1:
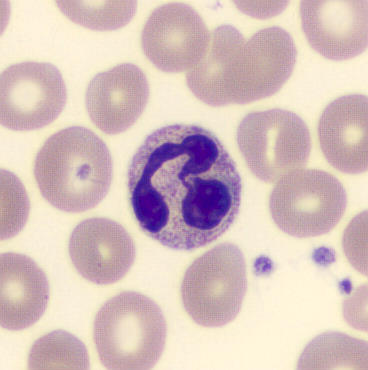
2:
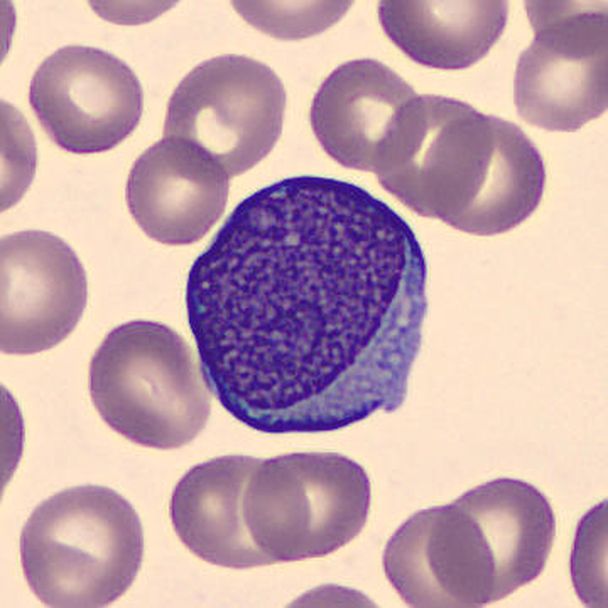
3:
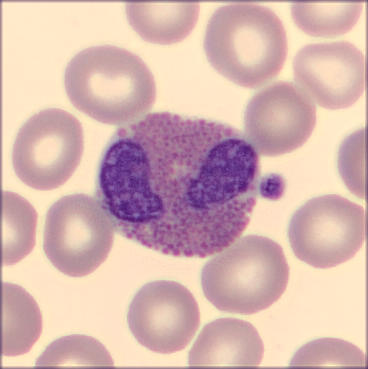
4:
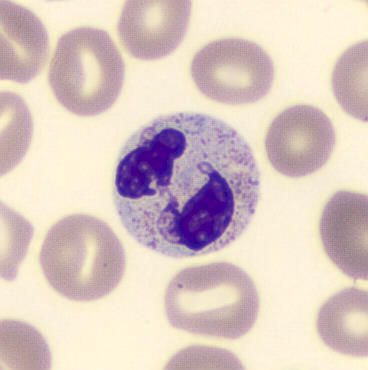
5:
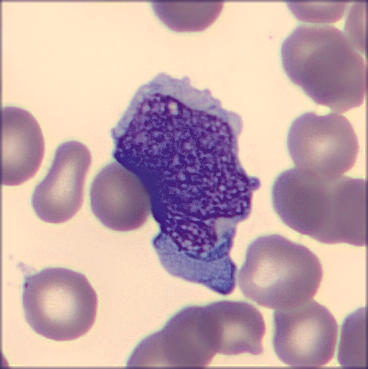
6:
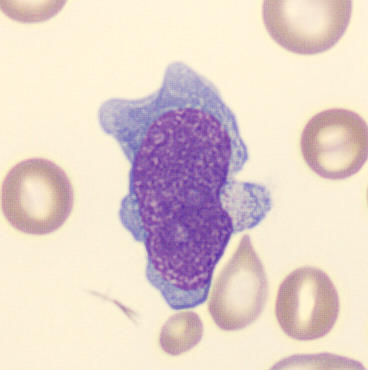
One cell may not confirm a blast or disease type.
Cells from blood smears; they may come from different patients.
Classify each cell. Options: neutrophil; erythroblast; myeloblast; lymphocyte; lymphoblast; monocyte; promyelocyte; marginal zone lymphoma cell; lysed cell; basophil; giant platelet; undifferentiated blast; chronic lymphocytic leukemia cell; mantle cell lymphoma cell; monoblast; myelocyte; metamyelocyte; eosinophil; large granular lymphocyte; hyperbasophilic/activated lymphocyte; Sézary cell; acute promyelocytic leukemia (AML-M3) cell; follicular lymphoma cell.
1: neutrophil
2: myeloblast
3: eosinophil
4: neutrophil
5: lymphoblast
6: hyperbasophilic/activated lymphocyte